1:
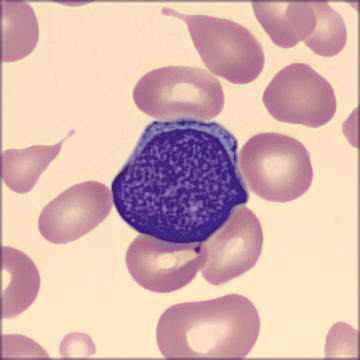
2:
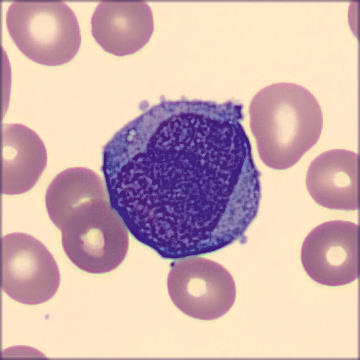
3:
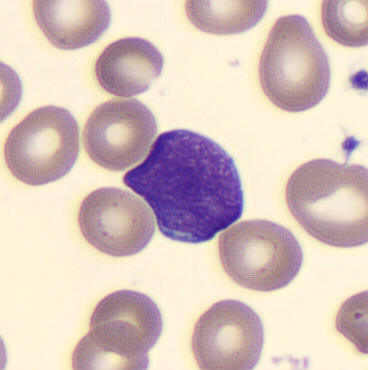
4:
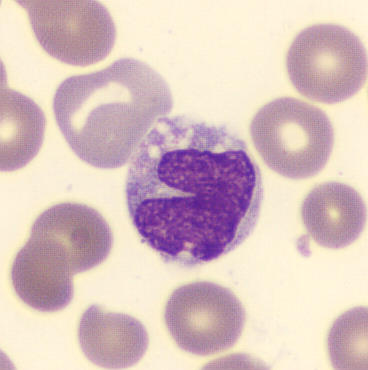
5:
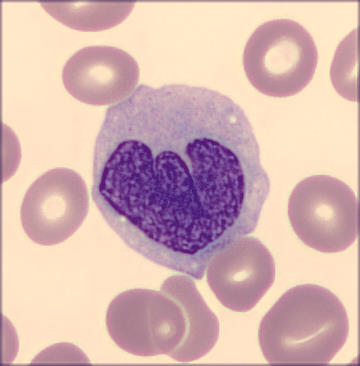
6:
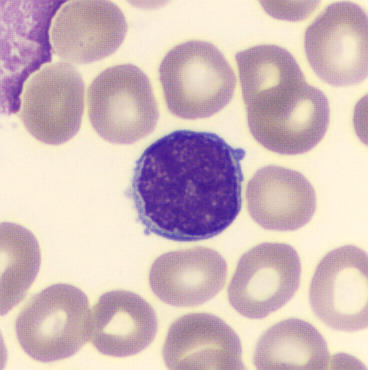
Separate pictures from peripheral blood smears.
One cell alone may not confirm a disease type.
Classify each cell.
1: undifferentiated blast
2: acute promyelocytic leukemia (AML-M3) cell
3: lymphoblast
4: monocyte
5: monocyte
6: marginal zone lymphoma cell